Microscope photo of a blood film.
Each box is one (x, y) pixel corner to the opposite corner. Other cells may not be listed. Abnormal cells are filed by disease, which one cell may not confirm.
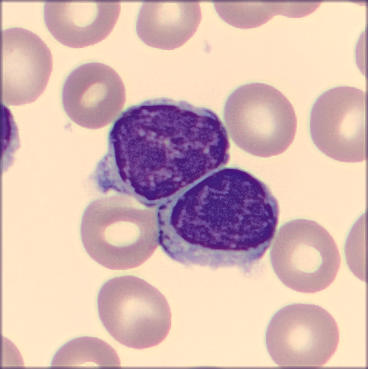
Chronic lymphocytic leukemia cell: (103, 96) to (228, 204)
Chronic lymphocytic leukemia cell: (156, 167) to (280, 271)